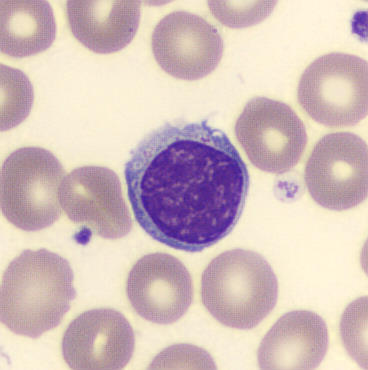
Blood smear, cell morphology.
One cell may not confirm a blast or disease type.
Lymphocyte.